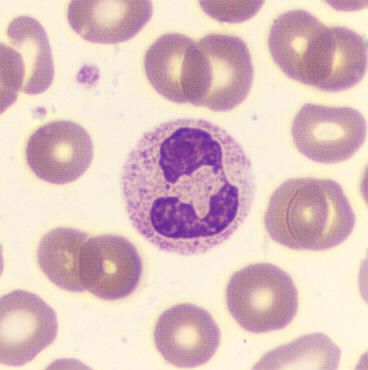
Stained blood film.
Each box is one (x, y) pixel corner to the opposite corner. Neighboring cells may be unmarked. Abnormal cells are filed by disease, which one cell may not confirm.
Neutrophil: (118, 115) to (259, 260)